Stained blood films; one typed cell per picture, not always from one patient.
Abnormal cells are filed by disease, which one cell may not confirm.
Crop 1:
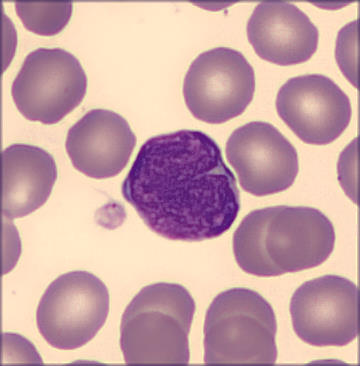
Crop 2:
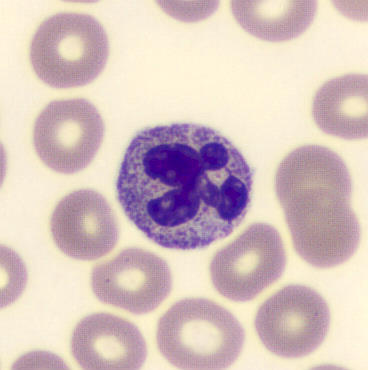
Crop 1: follicular lymphoma cell
Crop 2: neutrophil